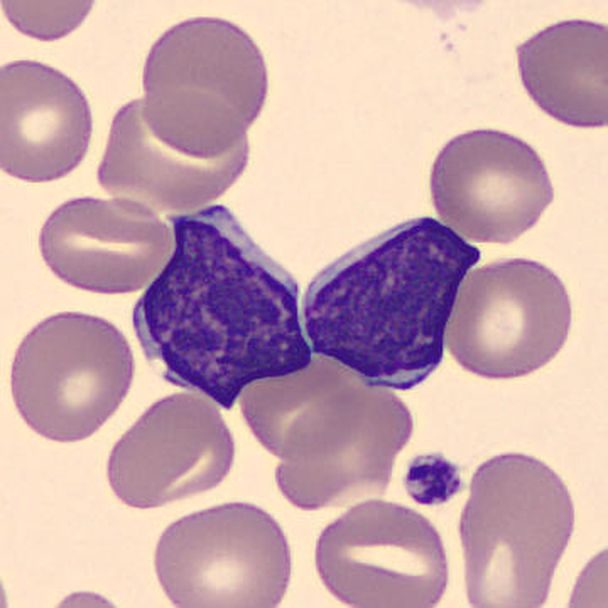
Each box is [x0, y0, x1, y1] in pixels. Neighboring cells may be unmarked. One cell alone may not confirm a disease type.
Microscope photo of a blood film.
Chronic lymphocytic leukemia cell: [136, 204, 307, 410]
Chronic lymphocytic leukemia cell: [303, 212, 478, 390]